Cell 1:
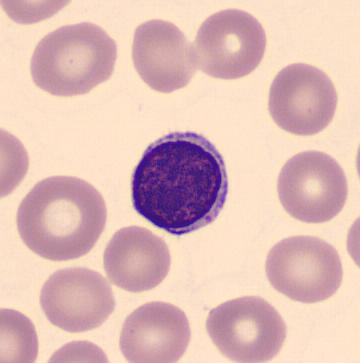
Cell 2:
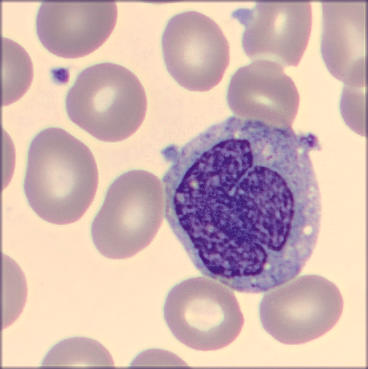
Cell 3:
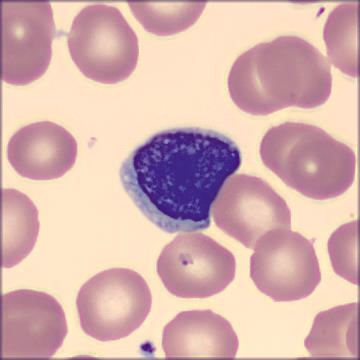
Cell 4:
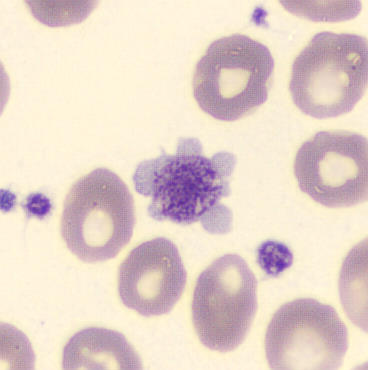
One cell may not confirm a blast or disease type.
Separate pictures from peripheral blood smears.
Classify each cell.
Cell 1: chronic lymphocytic leukemia cell
Cell 2: monocyte
Cell 3: chronic lymphocytic leukemia cell
Cell 4: giant platelet